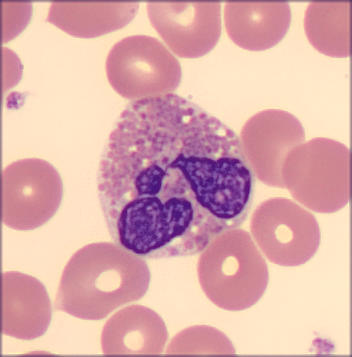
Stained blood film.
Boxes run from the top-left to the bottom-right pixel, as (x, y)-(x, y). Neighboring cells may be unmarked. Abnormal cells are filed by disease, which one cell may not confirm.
Eosinophil: (94, 90)-(253, 261)